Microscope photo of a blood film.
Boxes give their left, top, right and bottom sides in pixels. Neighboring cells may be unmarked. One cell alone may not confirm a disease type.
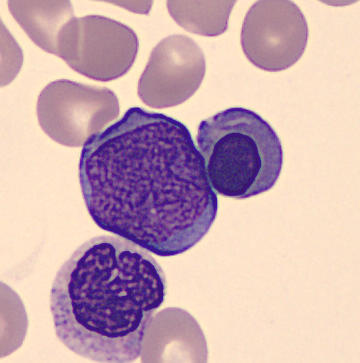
Myeloblast: left=77, top=107, right=218, bottom=257
Erythroblast: left=209, top=100, right=282, bottom=187